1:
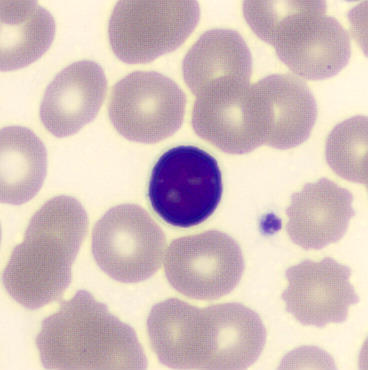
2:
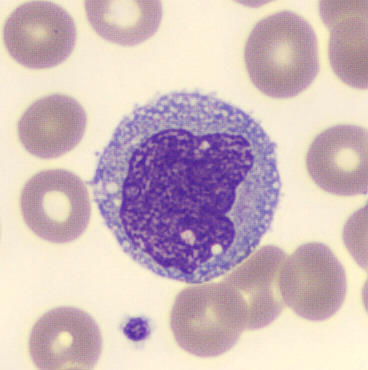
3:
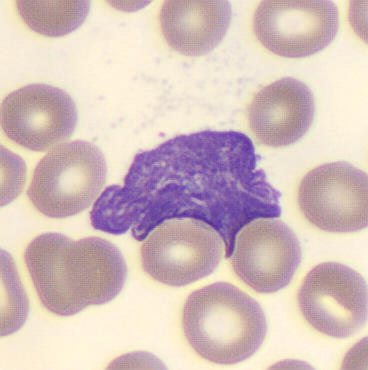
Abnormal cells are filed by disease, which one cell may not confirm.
Stained blood films; one typed cell per picture, not always from one patient.
1: chronic lymphocytic leukemia cell
2: monocyte
3: lysed cell